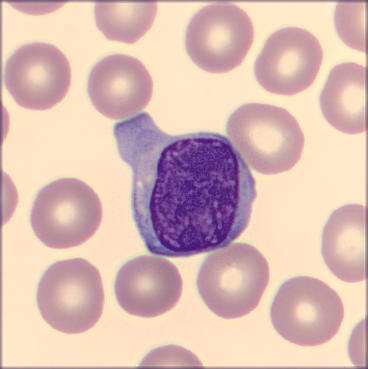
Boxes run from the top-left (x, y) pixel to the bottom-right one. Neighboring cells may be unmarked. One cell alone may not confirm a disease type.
Stained blood film.
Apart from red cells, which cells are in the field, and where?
Lymphocyte: (91, 99) to (227, 234)